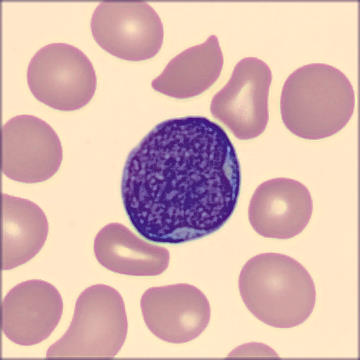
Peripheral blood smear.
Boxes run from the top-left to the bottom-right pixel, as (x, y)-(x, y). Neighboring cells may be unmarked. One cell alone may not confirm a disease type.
Undifferentiated blast: (120, 114)-(243, 244)